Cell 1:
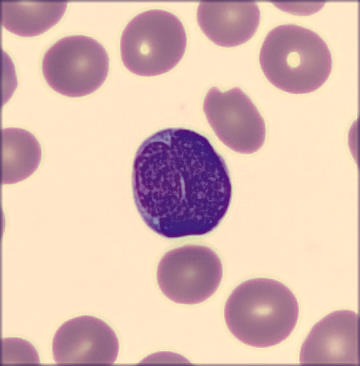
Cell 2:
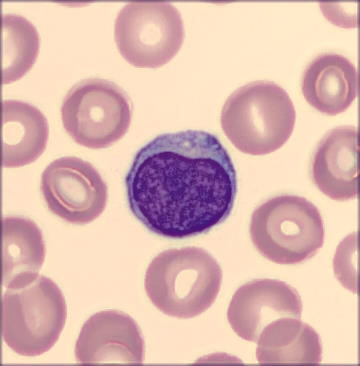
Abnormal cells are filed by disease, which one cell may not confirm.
Separate pictures from peripheral blood smears.
Cell 1: follicular lymphoma cell
Cell 2: lymphocyte